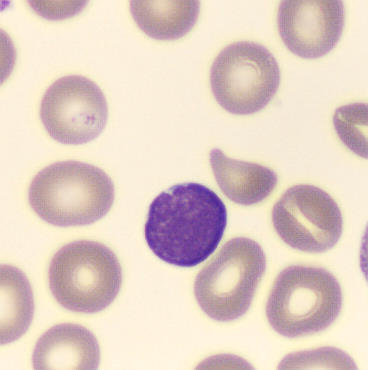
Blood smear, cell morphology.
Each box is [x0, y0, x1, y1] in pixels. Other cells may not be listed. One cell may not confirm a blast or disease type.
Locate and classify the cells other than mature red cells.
Follicular lymphoma cell: [141, 179, 229, 268]